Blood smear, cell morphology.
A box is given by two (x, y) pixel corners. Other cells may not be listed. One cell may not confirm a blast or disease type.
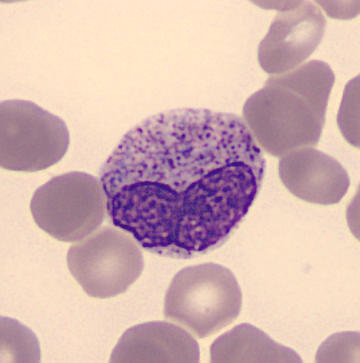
(97, 104)-(267, 261): metamyelocyte